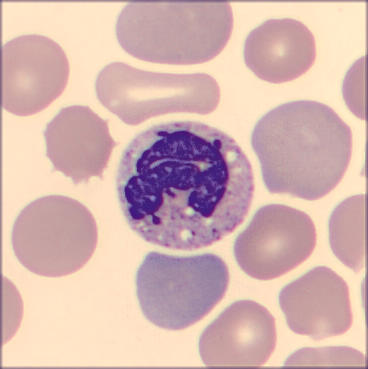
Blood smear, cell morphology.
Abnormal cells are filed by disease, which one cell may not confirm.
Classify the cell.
This is a neutrophil.